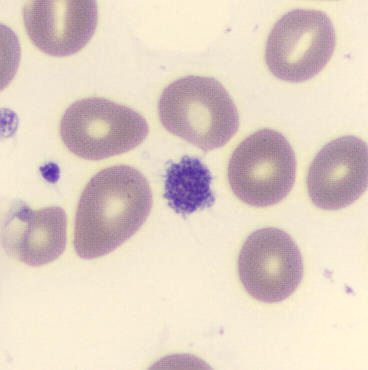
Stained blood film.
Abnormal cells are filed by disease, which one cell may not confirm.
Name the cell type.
Giant platelet.